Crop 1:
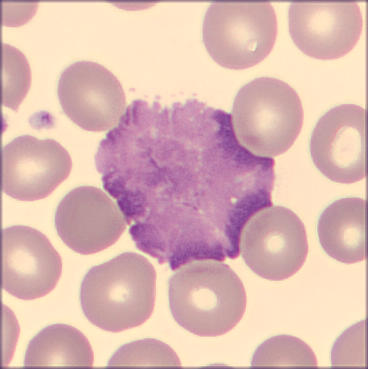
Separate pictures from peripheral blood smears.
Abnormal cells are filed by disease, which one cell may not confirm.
Lysed cell.
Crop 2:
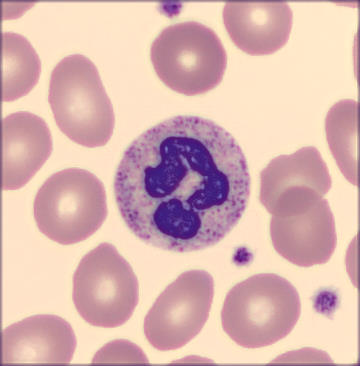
Neutrophil.